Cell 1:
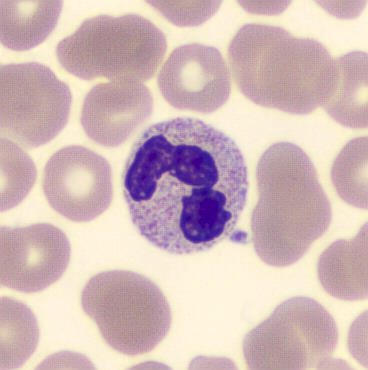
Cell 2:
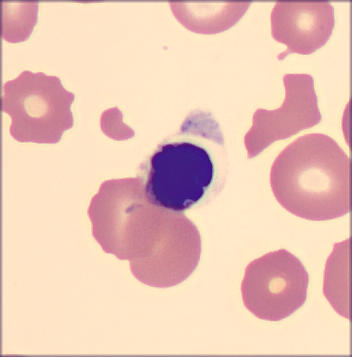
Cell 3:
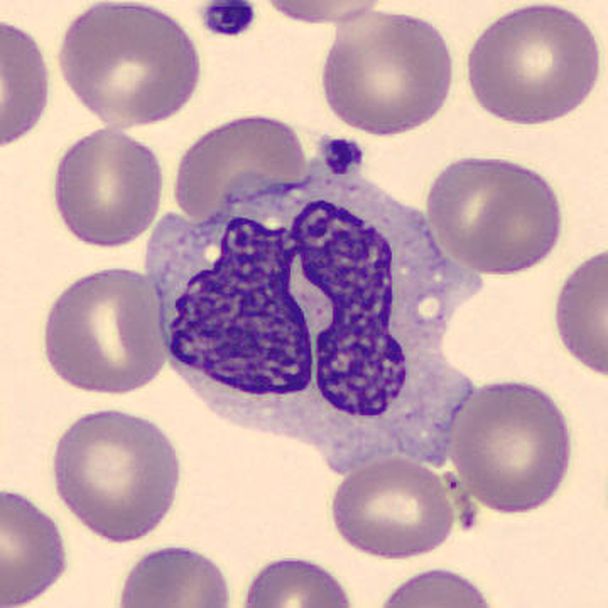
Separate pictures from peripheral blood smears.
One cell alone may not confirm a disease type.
Cell 1: neutrophil
Cell 2: erythroblast
Cell 3: monocyte